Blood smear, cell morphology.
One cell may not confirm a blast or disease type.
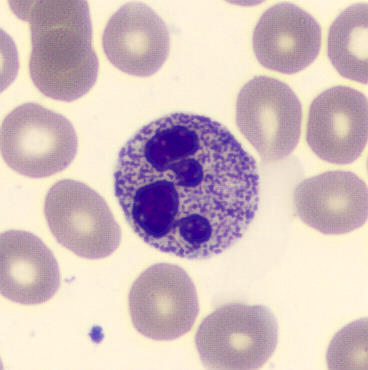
Neutrophil.